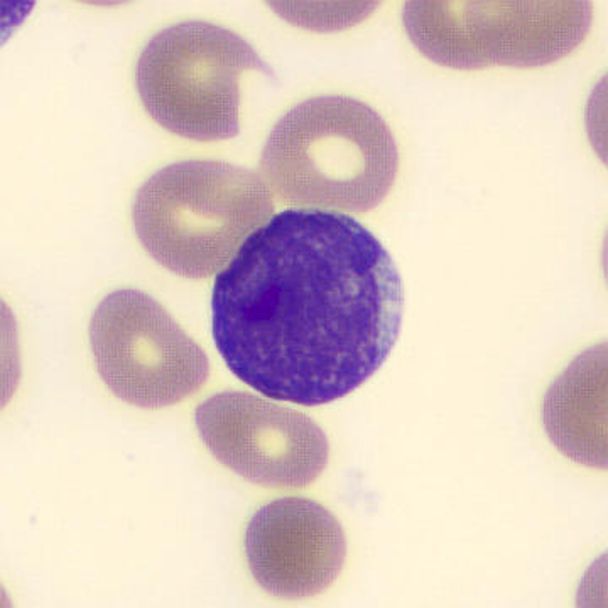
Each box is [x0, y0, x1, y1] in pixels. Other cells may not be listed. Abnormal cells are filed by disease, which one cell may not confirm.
Blood smear, cell morphology.
[207, 205, 410, 411]: undifferentiated blast